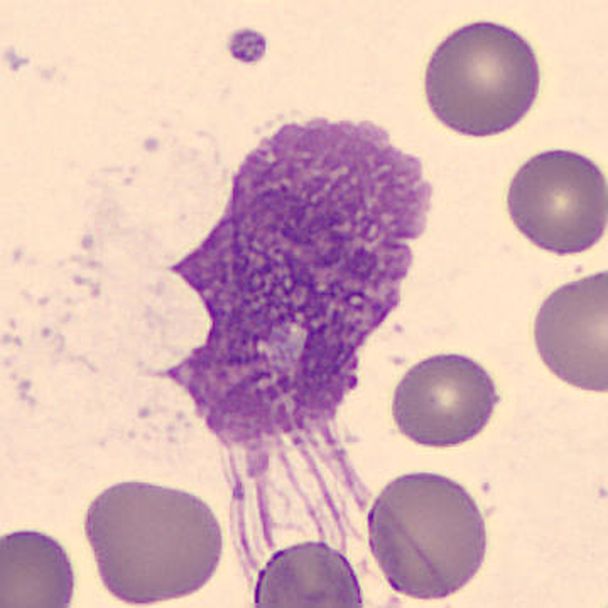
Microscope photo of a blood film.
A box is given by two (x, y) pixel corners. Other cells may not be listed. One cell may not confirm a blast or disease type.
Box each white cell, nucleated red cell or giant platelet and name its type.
Lysed cell: (161, 119)-(430, 441)